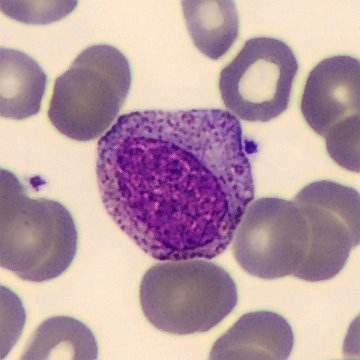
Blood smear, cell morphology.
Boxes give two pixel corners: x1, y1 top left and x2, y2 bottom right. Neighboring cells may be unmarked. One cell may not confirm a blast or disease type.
x1=92 y1=103 x2=256 y2=262: promyelocyte